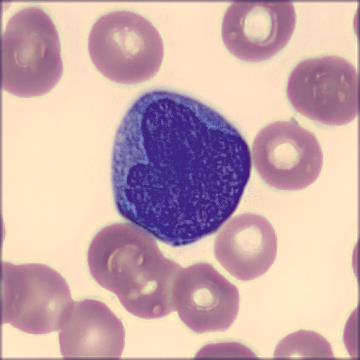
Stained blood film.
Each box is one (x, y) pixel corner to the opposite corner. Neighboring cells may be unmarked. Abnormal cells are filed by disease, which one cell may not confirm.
(107, 87) to (253, 246): myeloblast